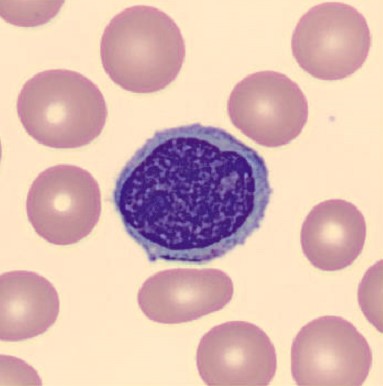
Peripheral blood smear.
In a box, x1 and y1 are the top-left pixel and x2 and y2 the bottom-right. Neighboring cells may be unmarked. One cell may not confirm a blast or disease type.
Mantle cell lymphoma cell: x1=111 y1=121 x2=274 y2=267